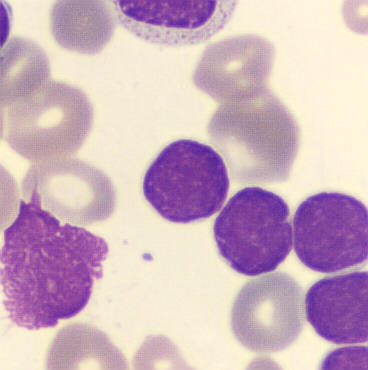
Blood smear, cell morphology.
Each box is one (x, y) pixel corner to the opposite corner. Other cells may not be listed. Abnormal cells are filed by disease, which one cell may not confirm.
Lysed cell: (1, 194) to (91, 320)
Follicular lymphoma cell: (132, 135) to (222, 221)
Follicular lymphoma cell: (211, 186) to (292, 276)
3 cells are marked: follicular lymphoma cell (2) and lysed cell (1).